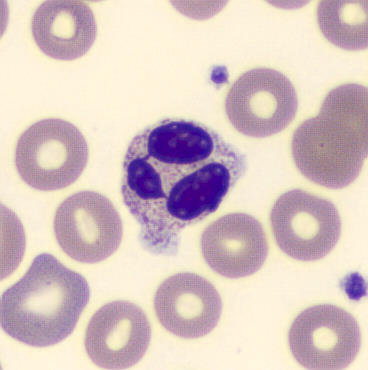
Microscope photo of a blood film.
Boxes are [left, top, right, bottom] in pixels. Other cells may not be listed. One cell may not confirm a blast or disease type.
Neutrophil: [118, 115, 246, 257]